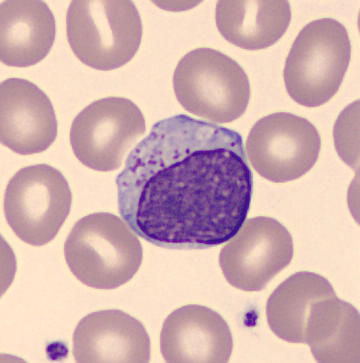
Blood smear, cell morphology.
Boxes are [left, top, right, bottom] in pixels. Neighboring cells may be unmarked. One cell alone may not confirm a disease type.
Large granular lymphocyte: [115, 112, 255, 253]